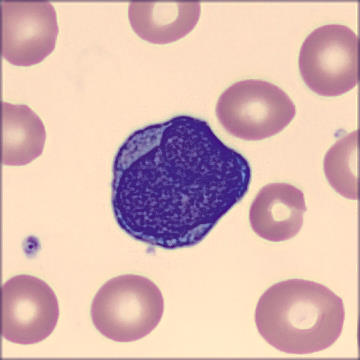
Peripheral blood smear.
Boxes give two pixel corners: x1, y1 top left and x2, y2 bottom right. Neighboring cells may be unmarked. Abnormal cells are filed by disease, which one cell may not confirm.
Acute promyelocytic leukemia (AML-M3) cell: x1=109 y1=113 x2=252 y2=253